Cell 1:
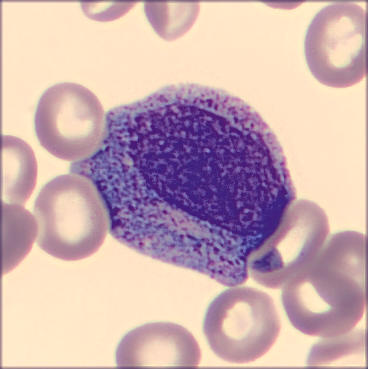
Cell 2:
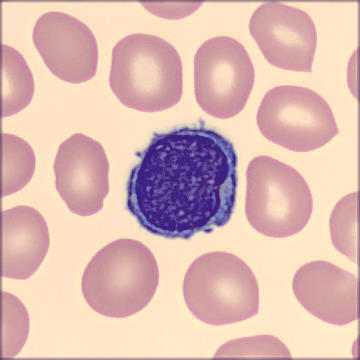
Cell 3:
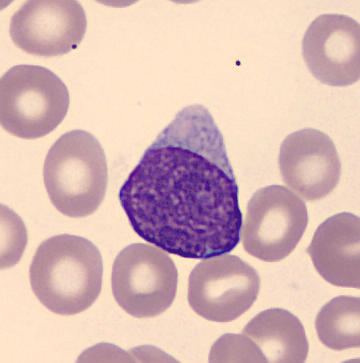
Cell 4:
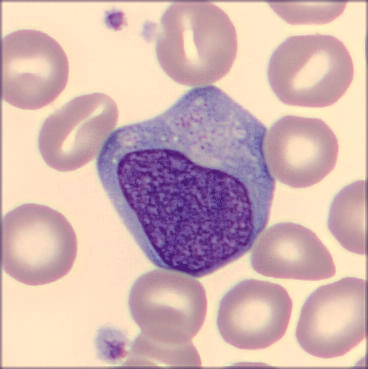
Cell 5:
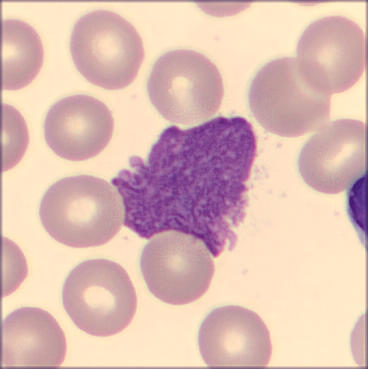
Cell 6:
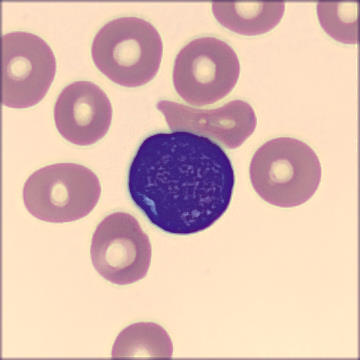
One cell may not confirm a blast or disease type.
Cells from blood smears; they may come from different patients.
Cell 1: promyelocyte
Cell 2: chronic lymphocytic leukemia cell
Cell 3: lymphoblast
Cell 4: hyperbasophilic/activated lymphocyte
Cell 5: lysed cell
Cell 6: lymphoblast